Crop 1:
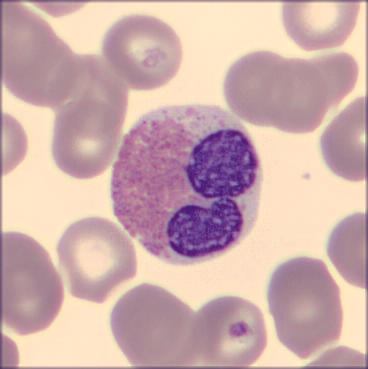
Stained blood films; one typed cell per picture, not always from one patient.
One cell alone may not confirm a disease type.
Eosinophil.
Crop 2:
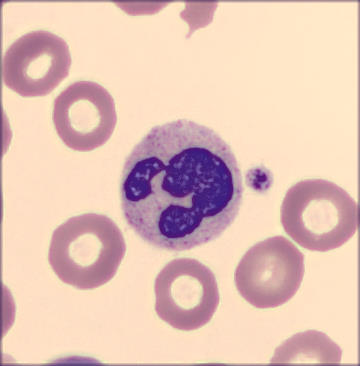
Neutrophil.
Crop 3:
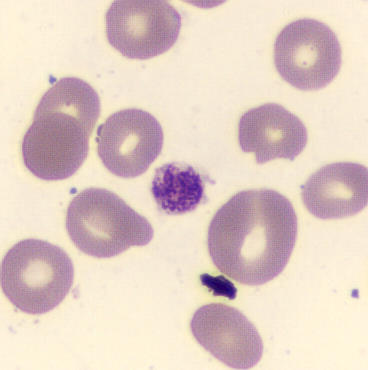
Giant platelet.
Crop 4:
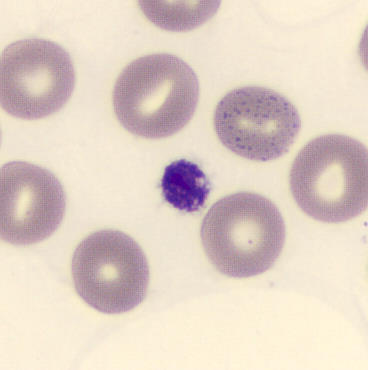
Giant platelet.
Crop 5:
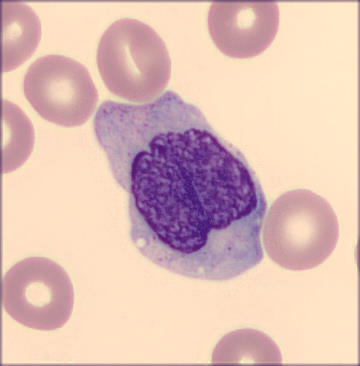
Monocyte.
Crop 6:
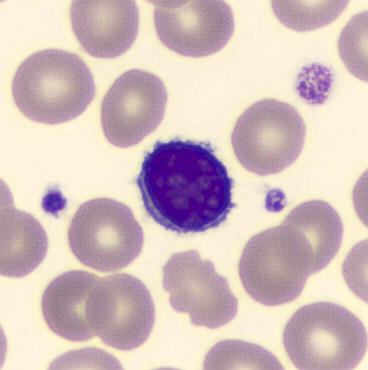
Lymphocyte.